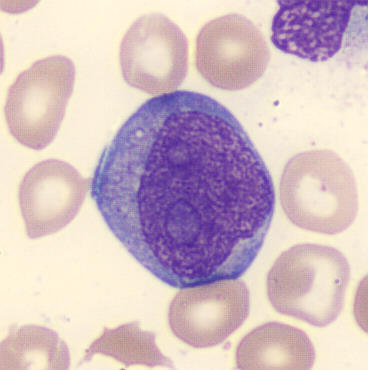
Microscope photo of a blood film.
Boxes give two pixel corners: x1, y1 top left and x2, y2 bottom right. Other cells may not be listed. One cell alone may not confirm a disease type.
Monoblast: x1=88 y1=86 x2=274 y2=293
Lysed cell: x1=268 y1=0 x2=367 y2=71